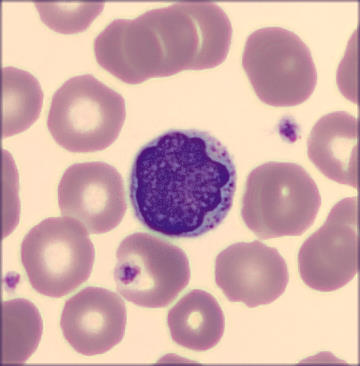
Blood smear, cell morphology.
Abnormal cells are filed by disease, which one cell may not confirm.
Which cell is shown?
Large granular lymphocyte.